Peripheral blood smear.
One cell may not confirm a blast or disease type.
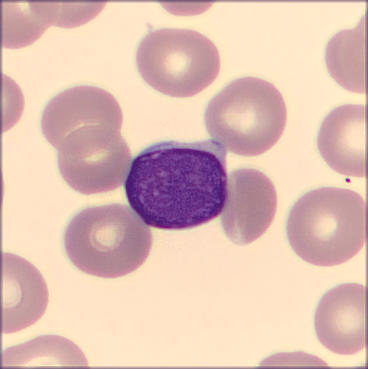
The cell is a lymphoblast.